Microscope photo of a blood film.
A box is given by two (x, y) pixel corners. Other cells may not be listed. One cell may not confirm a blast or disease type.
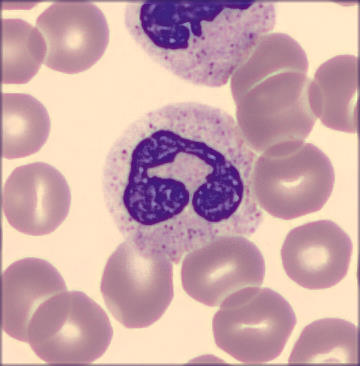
(100, 100)-(257, 265): neutrophil